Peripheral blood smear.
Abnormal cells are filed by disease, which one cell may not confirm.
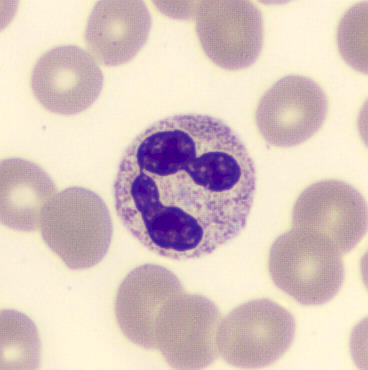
Neutrophil.